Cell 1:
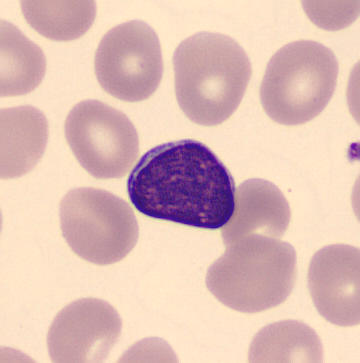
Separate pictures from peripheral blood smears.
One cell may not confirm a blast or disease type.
Chronic lymphocytic leukemia cell.
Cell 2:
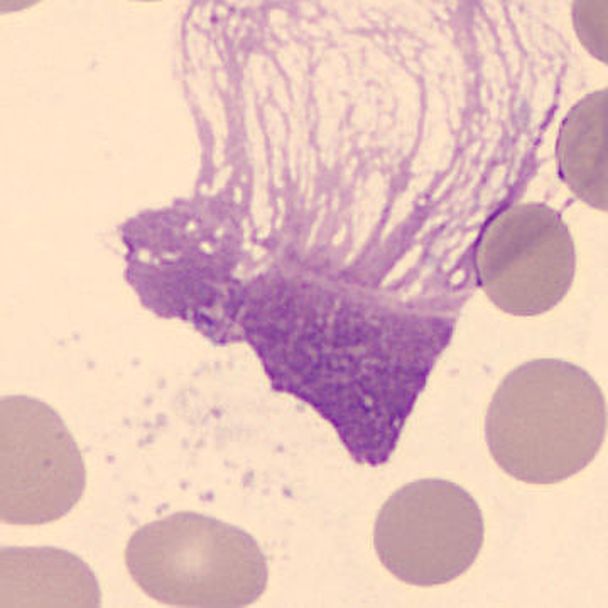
Lysed cell.